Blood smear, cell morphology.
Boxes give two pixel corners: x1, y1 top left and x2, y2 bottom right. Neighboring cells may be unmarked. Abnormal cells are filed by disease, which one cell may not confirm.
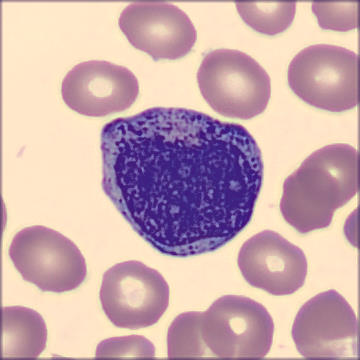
x1=98 y1=103 x2=267 y2=259: acute promyelocytic leukemia (AML-M3) cell